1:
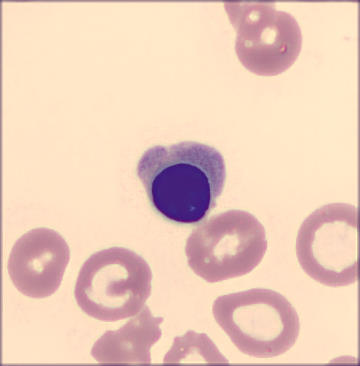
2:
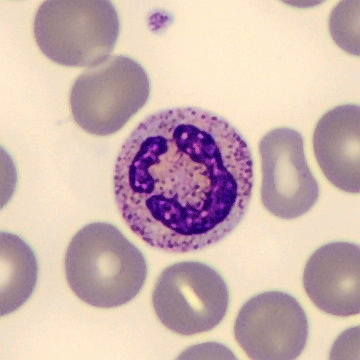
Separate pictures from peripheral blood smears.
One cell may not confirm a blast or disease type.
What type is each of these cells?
1: erythroblast
2: neutrophil